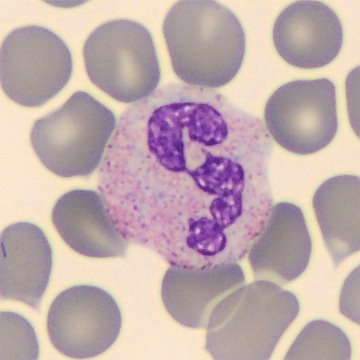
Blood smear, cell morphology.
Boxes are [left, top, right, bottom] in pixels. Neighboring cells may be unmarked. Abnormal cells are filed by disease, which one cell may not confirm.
Neutrophil: [98, 82, 276, 272]